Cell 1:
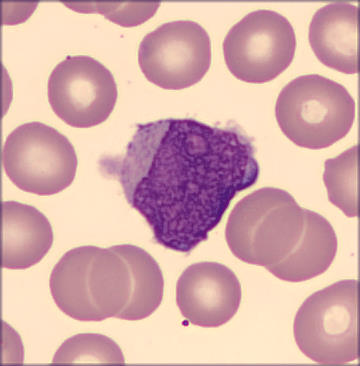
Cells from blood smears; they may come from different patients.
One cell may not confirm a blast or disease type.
Mantle cell lymphoma cell.
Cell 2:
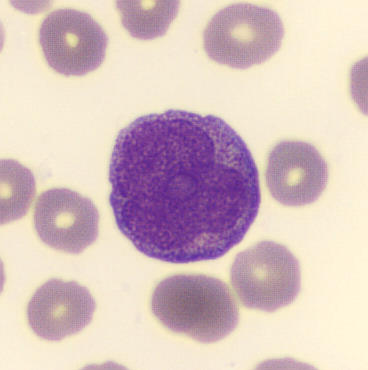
Acute promyelocytic leukemia (AML-M3) cell.